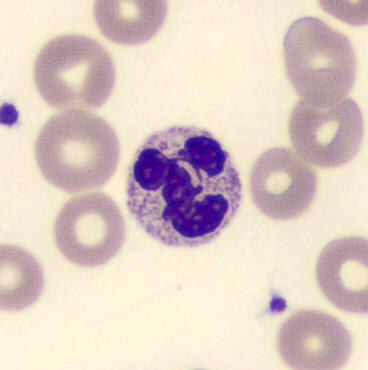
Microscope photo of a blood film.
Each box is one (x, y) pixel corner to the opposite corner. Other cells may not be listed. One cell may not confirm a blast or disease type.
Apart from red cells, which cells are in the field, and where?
Neutrophil: (125, 122) to (244, 251)